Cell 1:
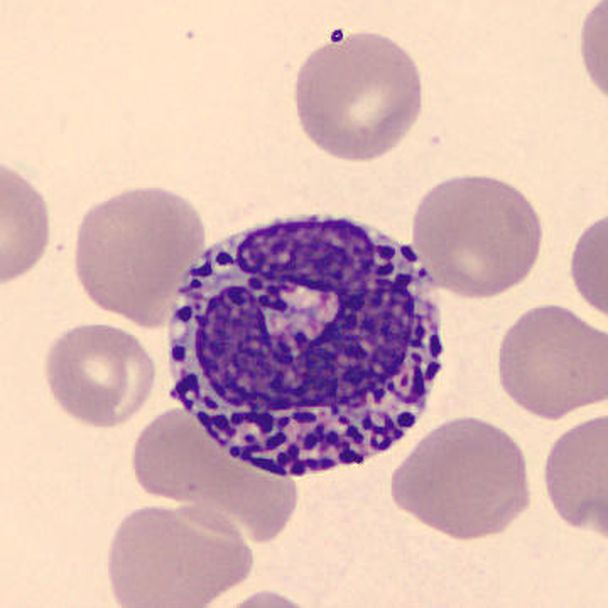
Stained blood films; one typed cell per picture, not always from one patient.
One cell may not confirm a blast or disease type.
Basophil.
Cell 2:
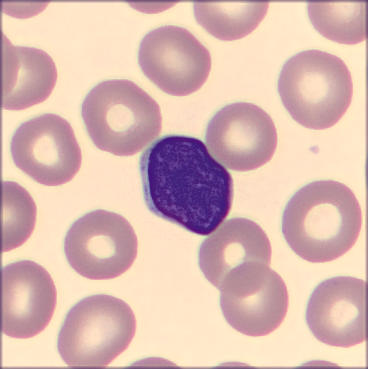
Follicular lymphoma cell.